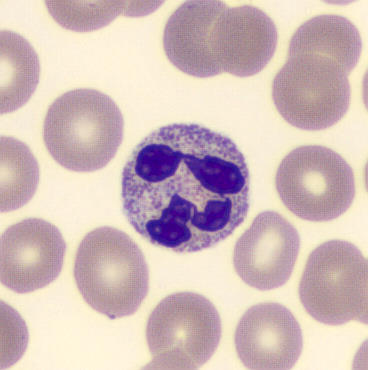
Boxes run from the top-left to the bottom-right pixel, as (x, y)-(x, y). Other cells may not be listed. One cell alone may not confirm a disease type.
Blood smear, cell morphology.
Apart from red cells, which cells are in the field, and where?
Neutrophil: (119, 119)-(254, 256)